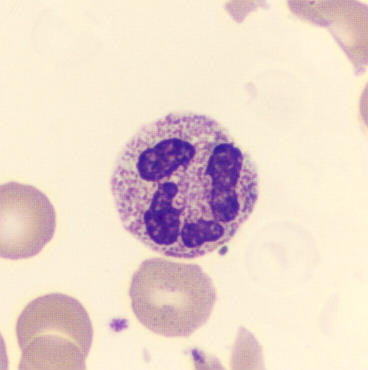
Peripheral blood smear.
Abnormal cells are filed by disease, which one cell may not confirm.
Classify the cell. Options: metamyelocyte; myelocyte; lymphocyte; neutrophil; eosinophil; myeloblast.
This is a neutrophil.